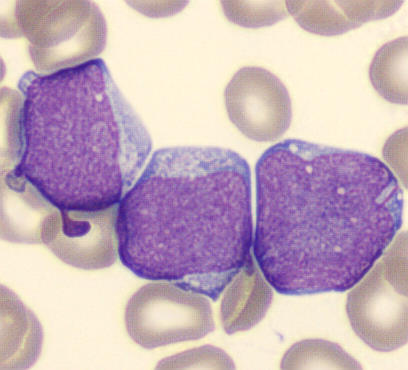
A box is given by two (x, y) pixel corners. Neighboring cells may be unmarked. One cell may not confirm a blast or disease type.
Peripheral blood smear.
3 cells are marked: myeloblast (3).
Myeloblast: (1, 53)-(152, 216)
Myeloblast: (114, 140)-(253, 285)
Myeloblast: (249, 132)-(405, 300)